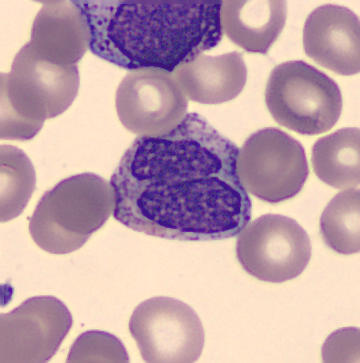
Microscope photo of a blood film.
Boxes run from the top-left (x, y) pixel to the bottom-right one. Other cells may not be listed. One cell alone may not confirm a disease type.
Metamyelocyte: (108, 112) to (253, 244)